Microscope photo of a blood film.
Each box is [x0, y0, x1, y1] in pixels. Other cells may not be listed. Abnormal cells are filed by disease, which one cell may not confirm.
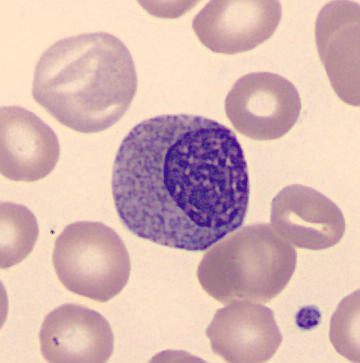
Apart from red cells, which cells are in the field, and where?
Myelocyte: [108, 112, 250, 254]